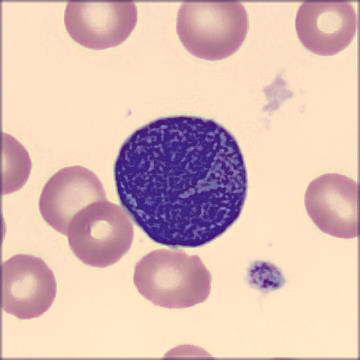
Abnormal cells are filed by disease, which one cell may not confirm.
Microscope photo of a blood film.
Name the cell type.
Acute promyelocytic leukemia (AML-M3) cell.